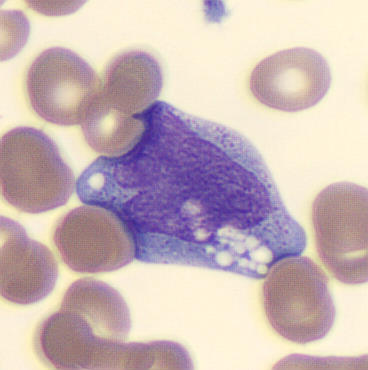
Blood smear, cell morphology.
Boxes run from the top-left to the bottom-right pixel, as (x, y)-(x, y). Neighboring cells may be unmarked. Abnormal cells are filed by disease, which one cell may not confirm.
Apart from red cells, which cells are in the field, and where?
Myeloblast: (74, 98)-(308, 281)